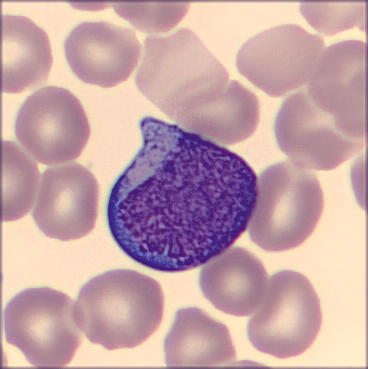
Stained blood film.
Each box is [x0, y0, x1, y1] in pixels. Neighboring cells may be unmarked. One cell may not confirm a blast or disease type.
Myeloblast: [101, 117, 258, 273]